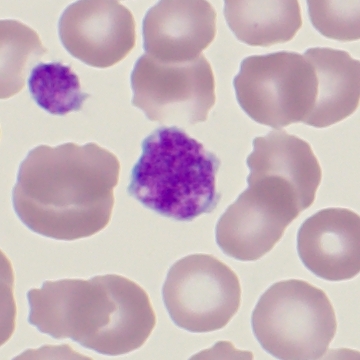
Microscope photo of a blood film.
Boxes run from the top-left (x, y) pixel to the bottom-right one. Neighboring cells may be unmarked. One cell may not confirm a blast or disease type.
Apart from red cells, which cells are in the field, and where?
Giant platelet: (125, 122) to (221, 222)